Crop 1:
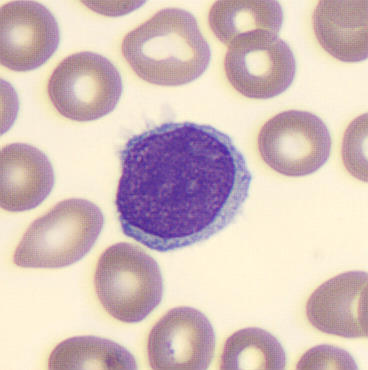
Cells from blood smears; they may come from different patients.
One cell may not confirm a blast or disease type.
Mantle cell lymphoma cell.
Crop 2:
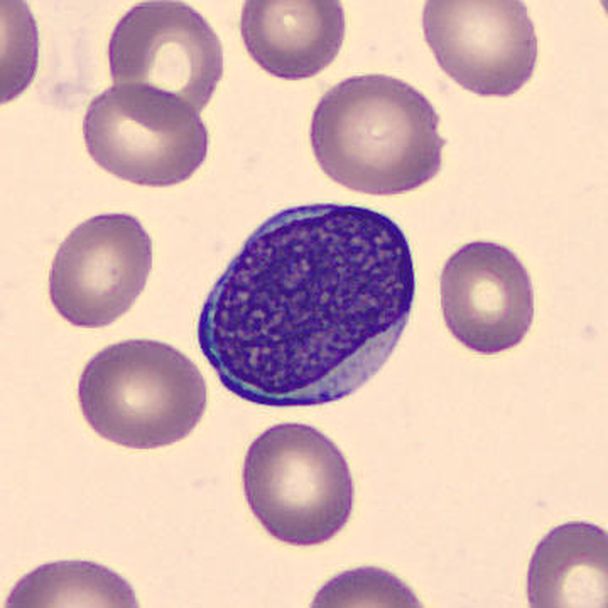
Undifferentiated blast.